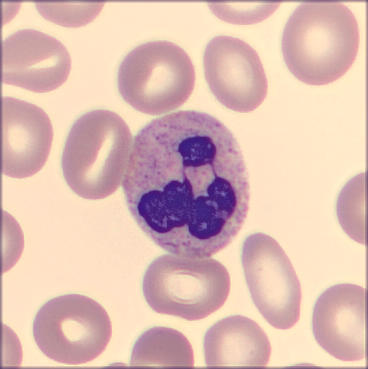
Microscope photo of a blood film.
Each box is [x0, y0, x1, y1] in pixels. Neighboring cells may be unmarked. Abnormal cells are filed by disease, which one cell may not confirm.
[122, 109, 252, 258]: neutrophil